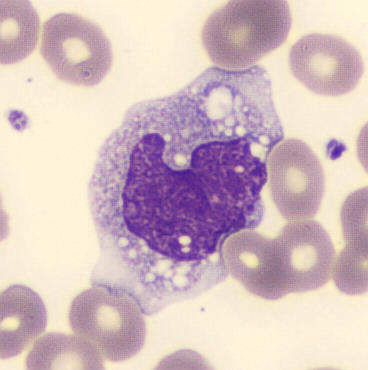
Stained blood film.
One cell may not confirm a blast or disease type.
The cell is a monocyte.